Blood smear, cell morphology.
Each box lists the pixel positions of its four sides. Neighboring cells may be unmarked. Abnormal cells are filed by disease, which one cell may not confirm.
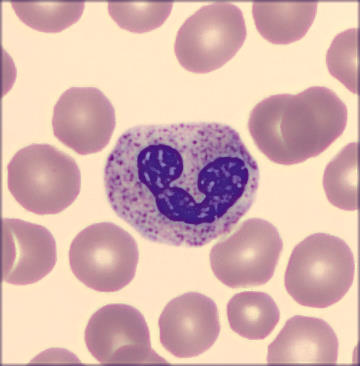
left=101, top=119, right=260, bottom=249: neutrophil